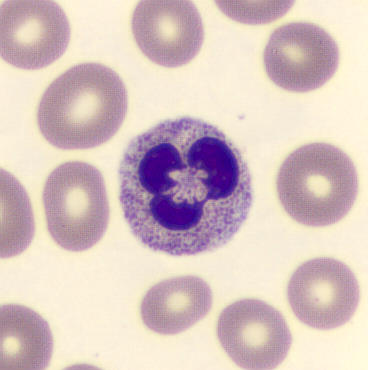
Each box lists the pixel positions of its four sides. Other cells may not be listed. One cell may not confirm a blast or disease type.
Peripheral blood smear.
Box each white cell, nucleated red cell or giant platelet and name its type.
Neutrophil: left=114, top=114, right=256, bottom=260